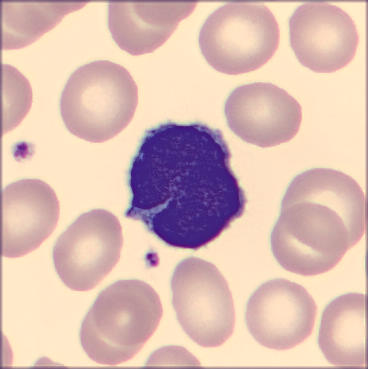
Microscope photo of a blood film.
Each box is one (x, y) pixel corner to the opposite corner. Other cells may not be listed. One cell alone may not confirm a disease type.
(124, 117) to (245, 248): Sézary cell